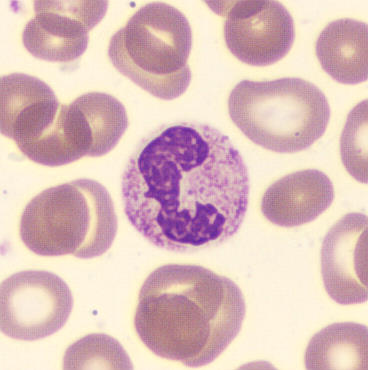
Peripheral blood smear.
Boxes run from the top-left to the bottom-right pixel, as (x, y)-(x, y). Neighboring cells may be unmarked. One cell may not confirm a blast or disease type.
Neutrophil: (120, 118)-(253, 256)